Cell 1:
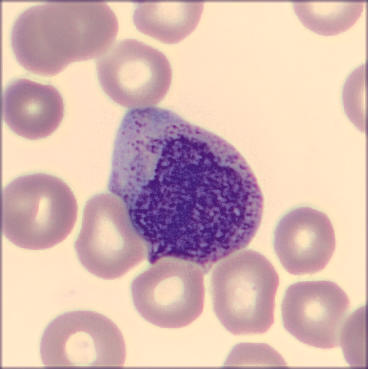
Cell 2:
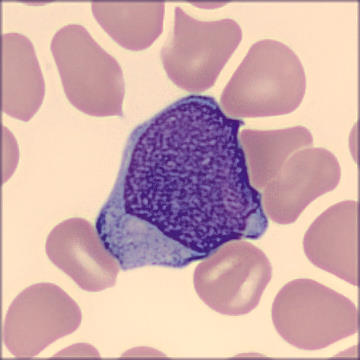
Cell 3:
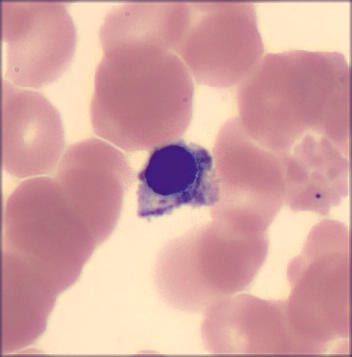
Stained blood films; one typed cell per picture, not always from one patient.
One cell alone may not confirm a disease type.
Cell 1: myelocyte
Cell 2: myeloblast
Cell 3: erythroblast